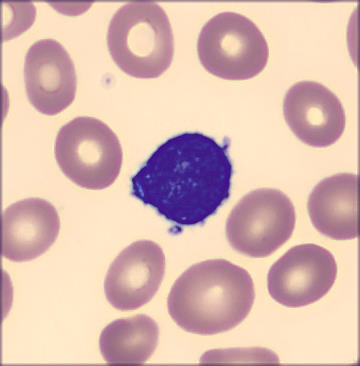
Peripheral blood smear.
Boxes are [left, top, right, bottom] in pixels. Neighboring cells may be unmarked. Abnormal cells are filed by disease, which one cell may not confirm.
Lymphocyte: [130, 129, 235, 228]